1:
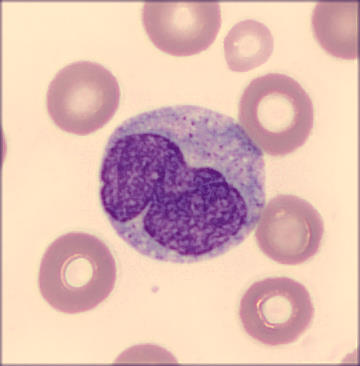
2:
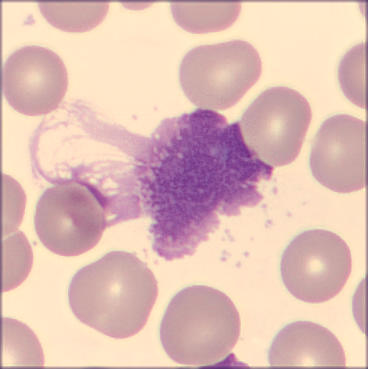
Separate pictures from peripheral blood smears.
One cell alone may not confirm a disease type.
1: monocyte
2: lysed cell